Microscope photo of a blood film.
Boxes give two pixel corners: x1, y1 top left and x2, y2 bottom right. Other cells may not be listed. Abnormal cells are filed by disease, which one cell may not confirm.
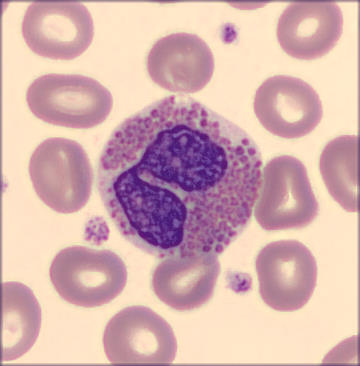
Eosinophil: x1=96 y1=94 x2=264 y2=261